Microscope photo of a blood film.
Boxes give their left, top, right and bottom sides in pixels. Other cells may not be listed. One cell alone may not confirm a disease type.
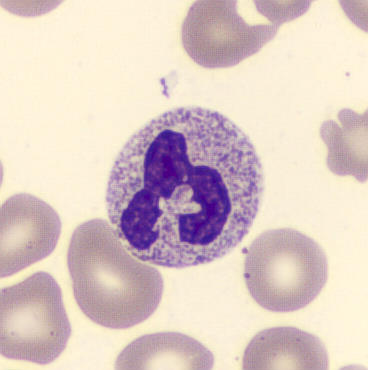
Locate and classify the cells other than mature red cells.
Neutrophil: left=103, top=104, right=266, bottom=270